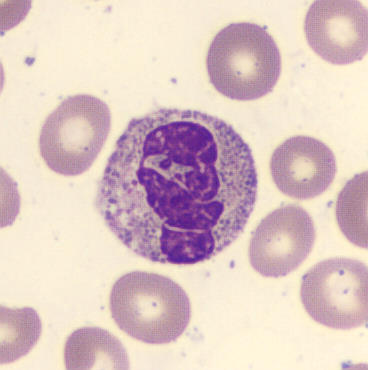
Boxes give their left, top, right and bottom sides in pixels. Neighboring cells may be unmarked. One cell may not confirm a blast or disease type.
Stained blood film.
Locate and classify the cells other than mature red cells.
Neutrophil: left=97, top=103, right=259, bottom=269